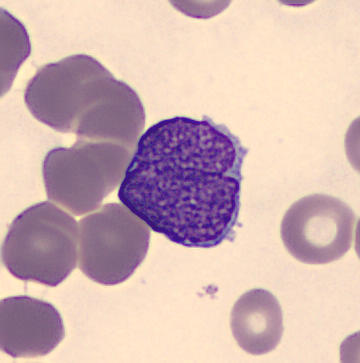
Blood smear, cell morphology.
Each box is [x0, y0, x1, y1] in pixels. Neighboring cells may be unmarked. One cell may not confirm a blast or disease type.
[118, 113, 249, 250]: lymphoblast